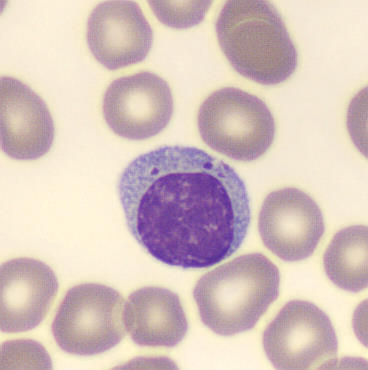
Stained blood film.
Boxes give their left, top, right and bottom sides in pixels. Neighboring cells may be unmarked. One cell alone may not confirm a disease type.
Large granular lymphocyte: left=115, top=141, right=253, bottom=272